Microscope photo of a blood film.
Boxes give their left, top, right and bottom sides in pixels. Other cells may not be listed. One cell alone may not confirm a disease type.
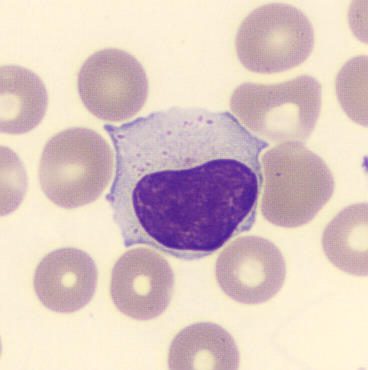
Large granular lymphocyte: left=107, top=103, right=267, bottom=260